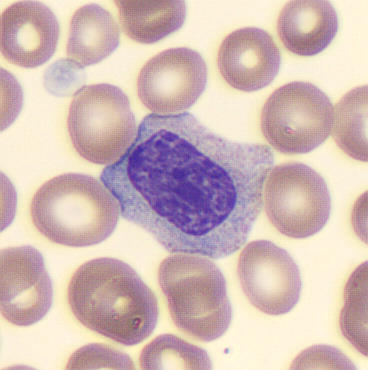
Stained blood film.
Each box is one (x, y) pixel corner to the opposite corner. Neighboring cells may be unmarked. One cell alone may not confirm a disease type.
Myelocyte: (99, 104) to (274, 259)